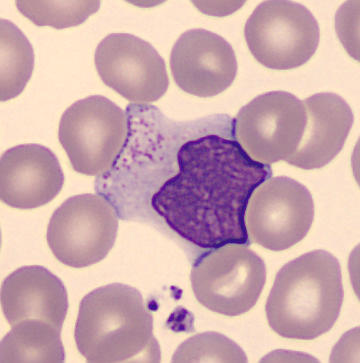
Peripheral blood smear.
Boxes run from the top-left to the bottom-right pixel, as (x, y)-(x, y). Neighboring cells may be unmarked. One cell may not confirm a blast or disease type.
Large granular lymphocyte: (91, 107)-(268, 266)